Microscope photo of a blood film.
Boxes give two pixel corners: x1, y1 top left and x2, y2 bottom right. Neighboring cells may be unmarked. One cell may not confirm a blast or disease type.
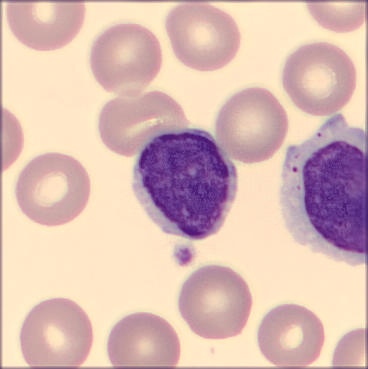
Chronic lymphocytic leukemia cell: x1=132 y1=124 x2=237 y2=239